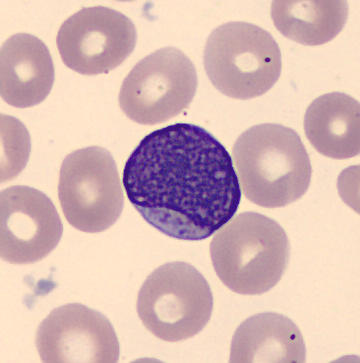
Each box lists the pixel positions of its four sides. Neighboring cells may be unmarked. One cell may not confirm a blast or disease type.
Stained blood film.
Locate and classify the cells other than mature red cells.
Myeloblast: left=120, top=121, right=241, bottom=242